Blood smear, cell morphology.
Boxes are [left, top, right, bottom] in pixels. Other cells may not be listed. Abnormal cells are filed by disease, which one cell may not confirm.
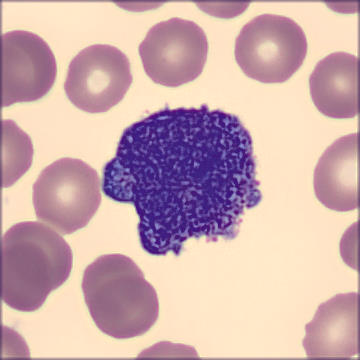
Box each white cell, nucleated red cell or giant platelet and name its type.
Acute promyelocytic leukemia (AML-M3) cell: [101, 104, 262, 256]